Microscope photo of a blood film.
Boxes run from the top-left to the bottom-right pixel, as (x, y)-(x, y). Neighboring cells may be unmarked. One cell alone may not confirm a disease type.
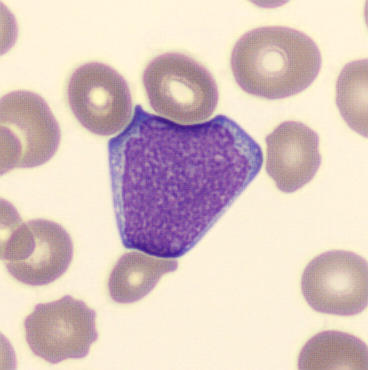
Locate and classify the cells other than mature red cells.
Myeloblast: (103, 102)-(263, 260)